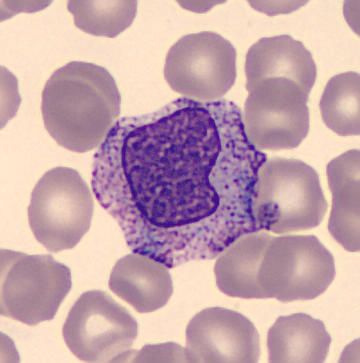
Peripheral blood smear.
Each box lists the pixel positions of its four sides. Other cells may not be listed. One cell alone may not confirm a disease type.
Myelocyte: left=90, top=95, right=263, bottom=270